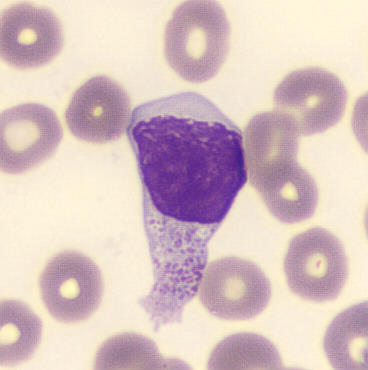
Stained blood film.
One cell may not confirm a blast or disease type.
This is a large granular lymphocyte.